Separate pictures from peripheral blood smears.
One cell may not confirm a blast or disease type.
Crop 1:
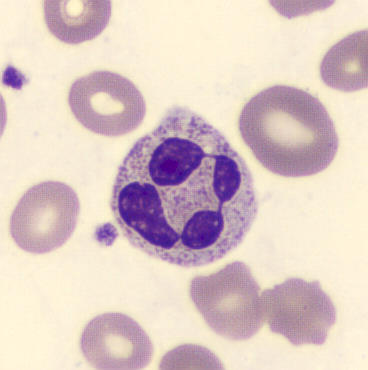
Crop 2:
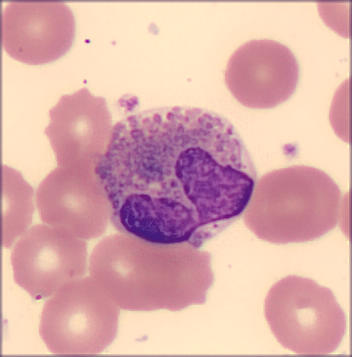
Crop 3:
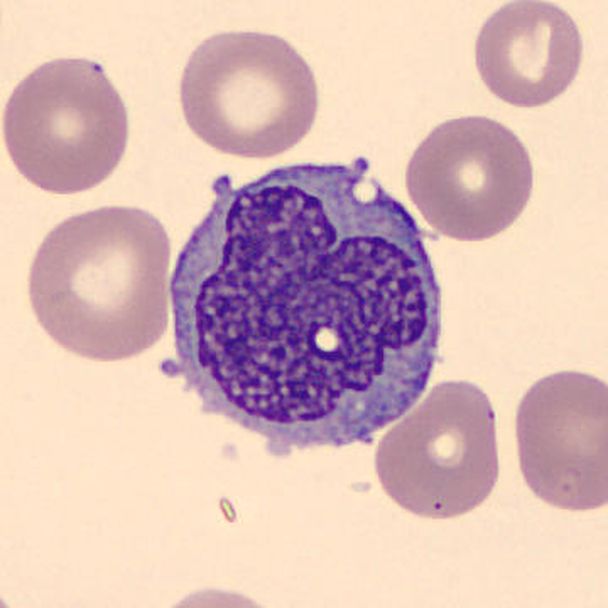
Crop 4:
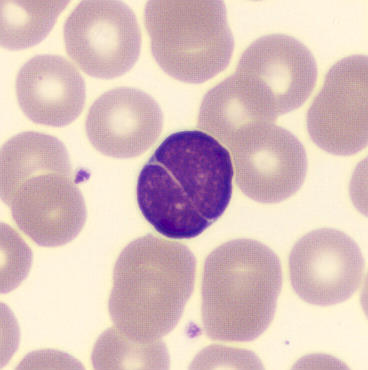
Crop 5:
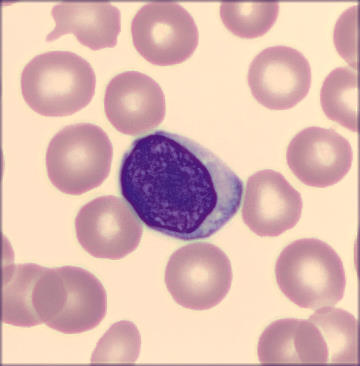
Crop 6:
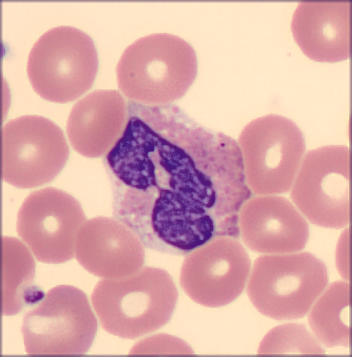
Crop 1: neutrophil
Crop 2: eosinophil
Crop 3: monoblast
Crop 4: follicular lymphoma cell
Crop 5: lymphocyte
Crop 6: eosinophil